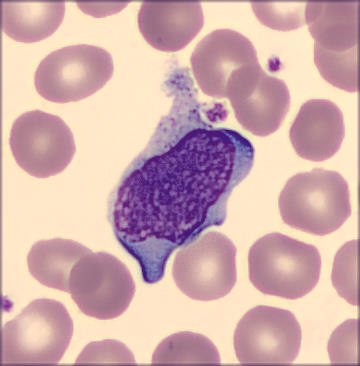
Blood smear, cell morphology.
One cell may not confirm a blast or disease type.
Classified as a hyperbasophilic/activated lymphocyte.